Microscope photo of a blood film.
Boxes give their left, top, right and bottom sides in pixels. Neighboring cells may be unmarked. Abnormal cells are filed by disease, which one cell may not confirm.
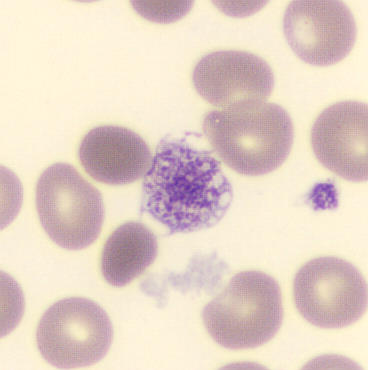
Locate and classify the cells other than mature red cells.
Giant platelet: left=140, top=129, right=232, bottom=235